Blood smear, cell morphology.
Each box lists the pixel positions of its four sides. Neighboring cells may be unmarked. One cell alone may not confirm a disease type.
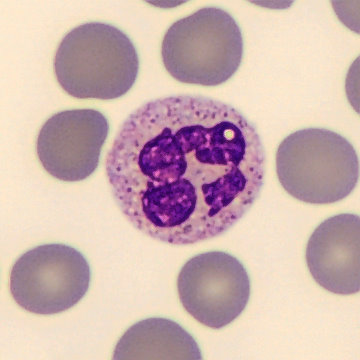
Neutrophil: left=103, top=92, right=269, bottom=247